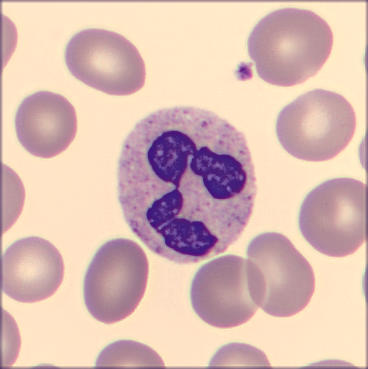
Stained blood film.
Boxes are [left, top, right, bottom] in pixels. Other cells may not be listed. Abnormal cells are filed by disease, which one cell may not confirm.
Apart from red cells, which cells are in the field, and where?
Neutrophil: [115, 105, 258, 266]